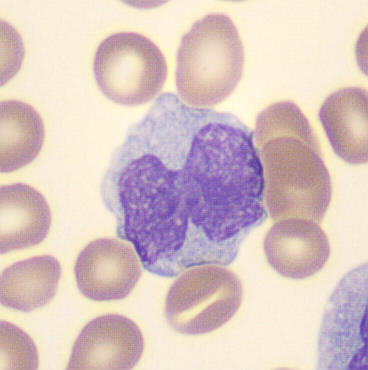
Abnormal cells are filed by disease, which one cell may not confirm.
Stained blood film.
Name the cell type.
Monocyte.